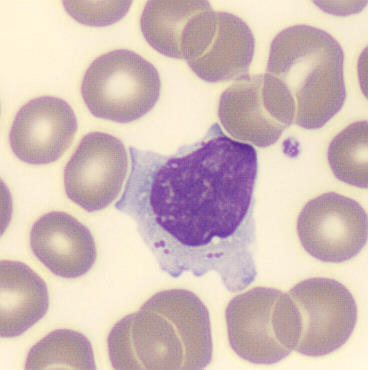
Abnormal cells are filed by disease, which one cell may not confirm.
Peripheral blood smear.
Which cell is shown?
This is a large granular lymphocyte.